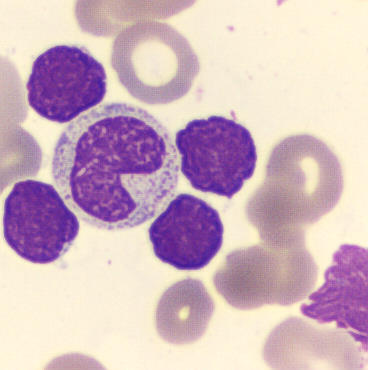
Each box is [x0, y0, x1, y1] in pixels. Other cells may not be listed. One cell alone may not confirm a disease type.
Stained blood film.
Follicular lymphoma cell: [24, 43, 107, 121]
Follicular lymphoma cell: [141, 178, 205, 302]
Follicular lymphoma cell: [172, 112, 258, 197]
3 cells are marked: follicular lymphoma cell (3).